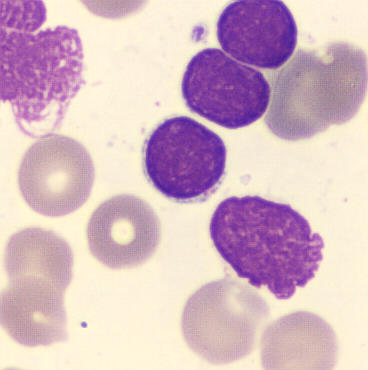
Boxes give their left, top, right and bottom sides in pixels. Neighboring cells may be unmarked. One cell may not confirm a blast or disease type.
Stained blood film.
3 cells are marked: follicular lymphoma cell (2) and lysed cell (1).
left=0, top=0, right=81, bottom=144: lysed cell
left=142, top=115, right=227, bottom=202: follicular lymphoma cell
left=165, top=23, right=279, bottom=117: follicular lymphoma cell